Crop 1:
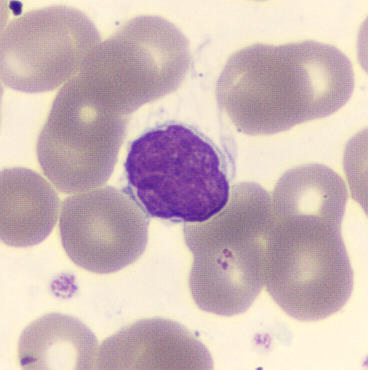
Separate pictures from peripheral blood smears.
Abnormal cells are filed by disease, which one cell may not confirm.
Sézary cell.
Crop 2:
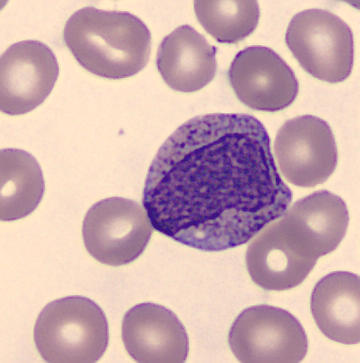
Myelocyte.
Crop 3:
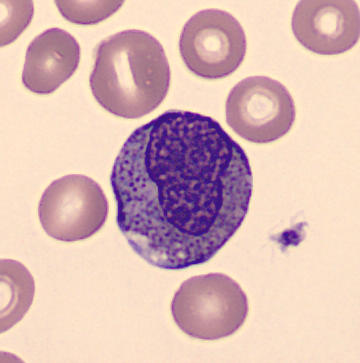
Myelocyte.
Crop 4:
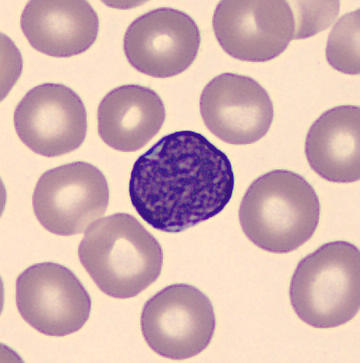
Lymphoblast.